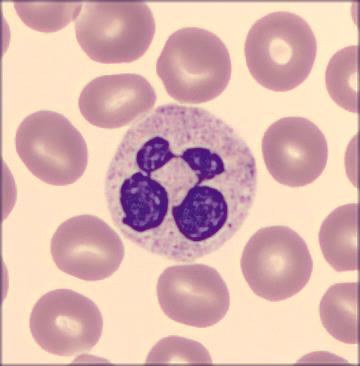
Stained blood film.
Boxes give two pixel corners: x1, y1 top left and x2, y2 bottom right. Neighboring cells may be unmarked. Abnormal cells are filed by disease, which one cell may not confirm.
x1=103 y1=104 x2=258 y2=262: neutrophil